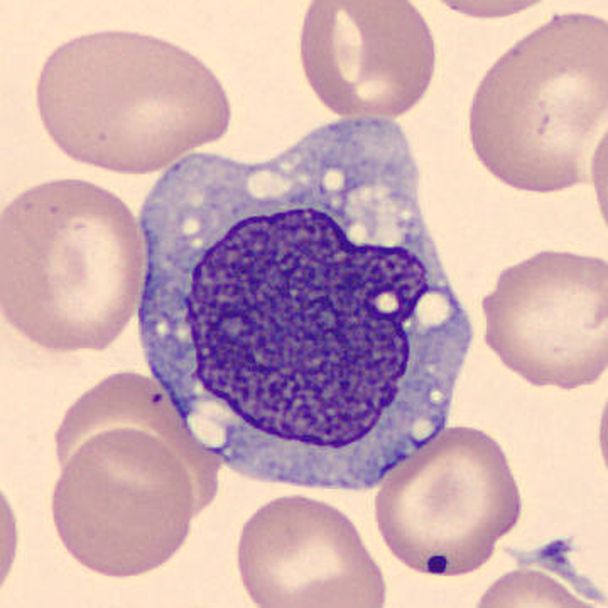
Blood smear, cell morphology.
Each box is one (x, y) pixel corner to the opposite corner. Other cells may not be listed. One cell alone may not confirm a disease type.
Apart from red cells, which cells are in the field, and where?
Monocyte: (134, 111) to (472, 491)